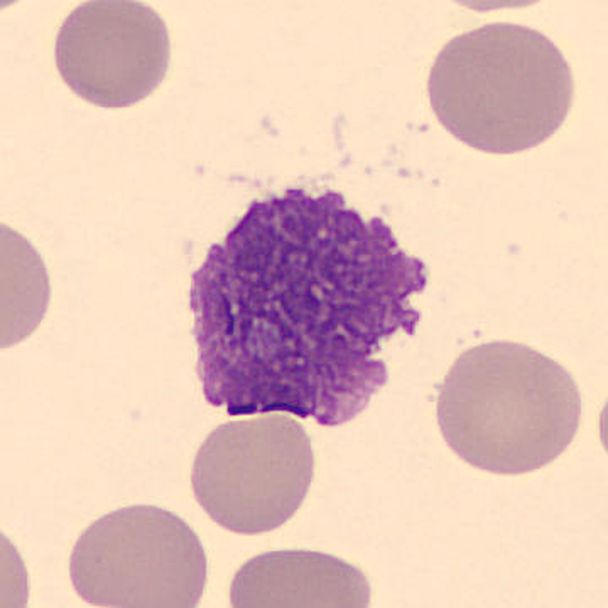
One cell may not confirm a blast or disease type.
Microscope photo of a blood film.
Lysed cell.